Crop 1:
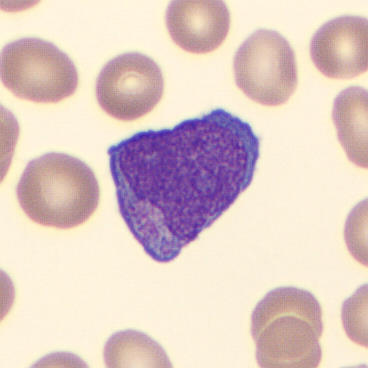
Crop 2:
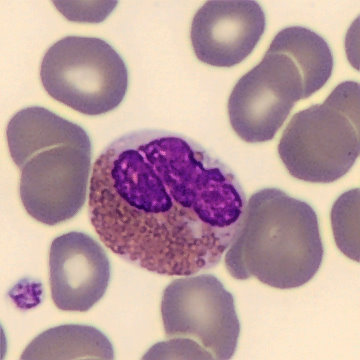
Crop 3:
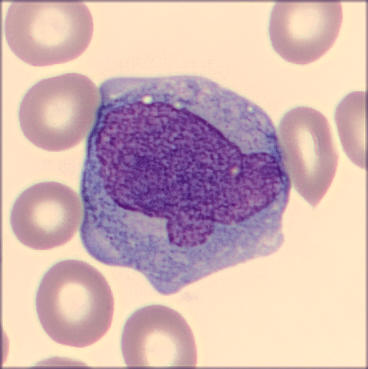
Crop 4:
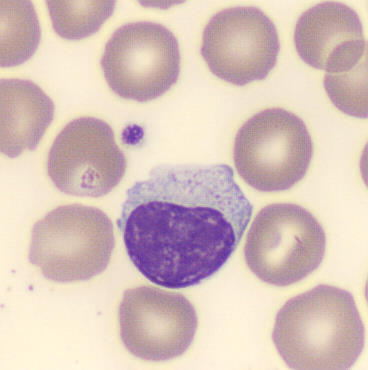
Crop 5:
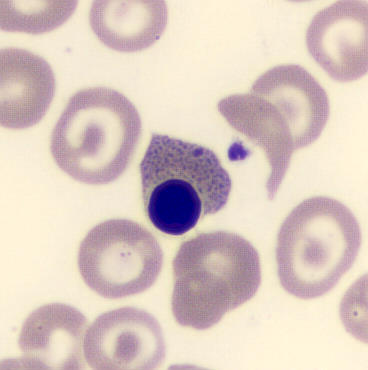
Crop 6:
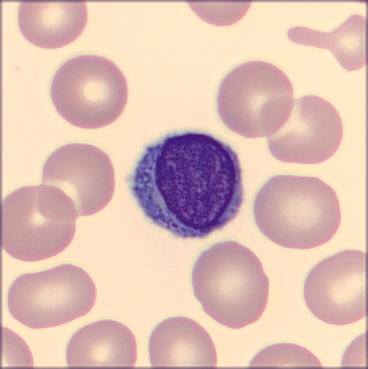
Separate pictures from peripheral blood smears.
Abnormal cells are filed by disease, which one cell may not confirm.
Crop 1: acute promyelocytic leukemia (AML-M3) cell
Crop 2: eosinophil
Crop 3: monoblast
Crop 4: large granular lymphocyte
Crop 5: erythroblast
Crop 6: lymphocyte